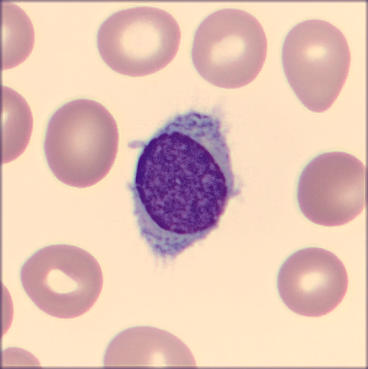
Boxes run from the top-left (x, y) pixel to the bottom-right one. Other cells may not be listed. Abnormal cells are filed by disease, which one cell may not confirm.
Microscope photo of a blood film.
(128, 107) to (235, 258): marginal zone lymphoma cell